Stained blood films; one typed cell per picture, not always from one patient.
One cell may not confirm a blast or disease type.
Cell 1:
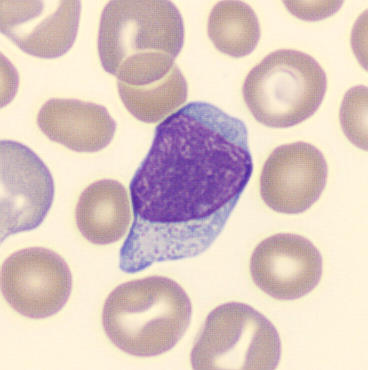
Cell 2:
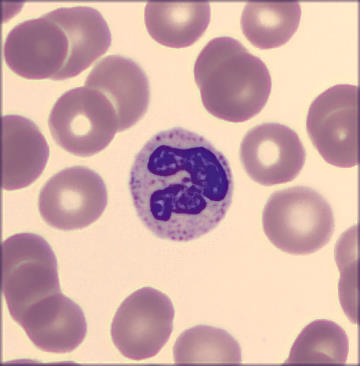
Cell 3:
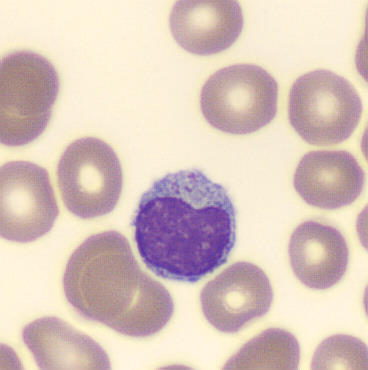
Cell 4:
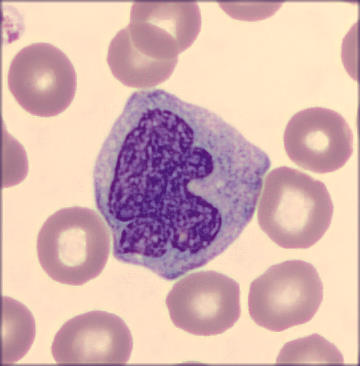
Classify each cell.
Cell 1: hyperbasophilic/activated lymphocyte
Cell 2: neutrophil
Cell 3: large granular lymphocyte
Cell 4: monocyte